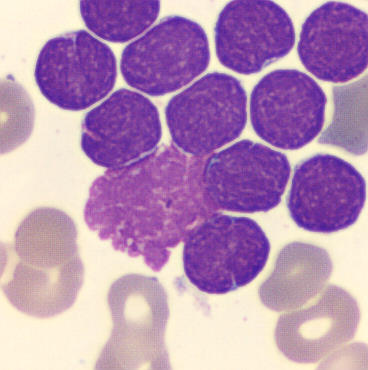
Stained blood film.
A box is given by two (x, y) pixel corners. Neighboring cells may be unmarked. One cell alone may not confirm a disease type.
Follicular lymphoma cell: (25, 22)-(115, 97)
Follicular lymphoma cell: (74, 79)-(147, 154)
Follicular lymphoma cell: (120, 5)-(197, 85)
Follicular lymphoma cell: (171, 76)-(232, 136)
Follicular lymphoma cell: (173, 223)-(255, 281)
Follicular lymphoma cell: (198, 139)-(290, 214)
Follicular lymphoma cell: (239, 54)-(331, 134)
Follicular lymphoma cell: (290, 153)-(363, 228)
8 cells are marked: follicular lymphoma cell (8).